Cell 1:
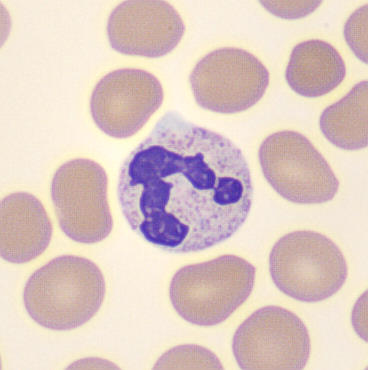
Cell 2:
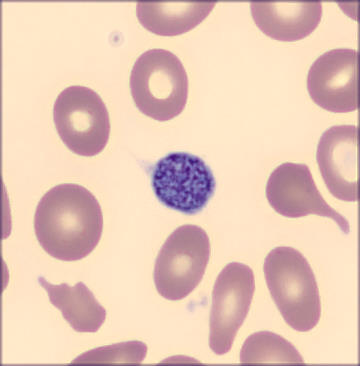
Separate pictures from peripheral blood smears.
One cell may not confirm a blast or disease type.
Cell 1: neutrophil
Cell 2: giant platelet